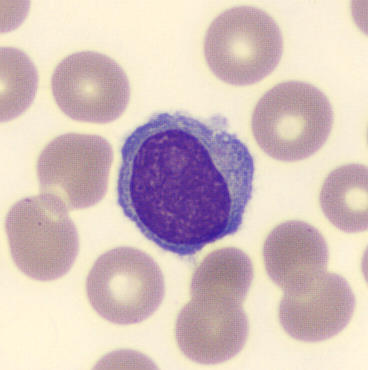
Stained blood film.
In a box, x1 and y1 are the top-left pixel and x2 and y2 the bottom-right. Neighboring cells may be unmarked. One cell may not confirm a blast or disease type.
Marginal zone lymphoma cell: x1=114 y1=106 x2=256 y2=257